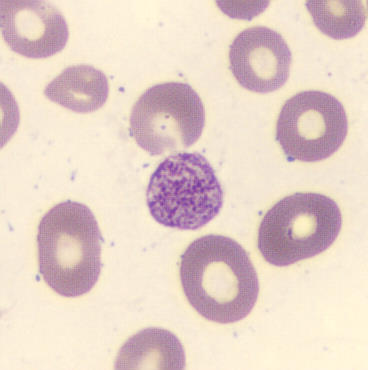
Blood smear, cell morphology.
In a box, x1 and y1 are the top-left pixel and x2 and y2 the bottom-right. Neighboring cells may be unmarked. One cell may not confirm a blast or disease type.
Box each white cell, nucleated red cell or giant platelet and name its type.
Giant platelet: x1=142 y1=151 x2=226 y2=232